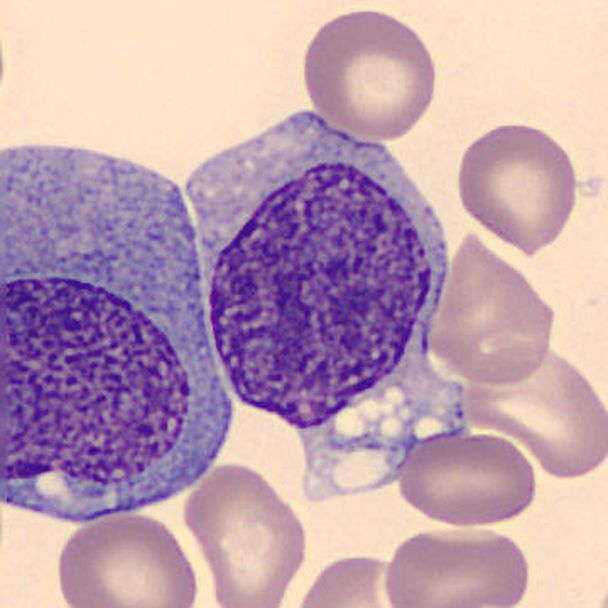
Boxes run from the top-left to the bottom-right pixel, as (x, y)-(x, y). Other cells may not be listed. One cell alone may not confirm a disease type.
Microscope photo of a blood film.
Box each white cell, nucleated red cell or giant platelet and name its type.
Monoblast: (1, 141)-(233, 523)
Monoblast: (189, 104)-(449, 486)